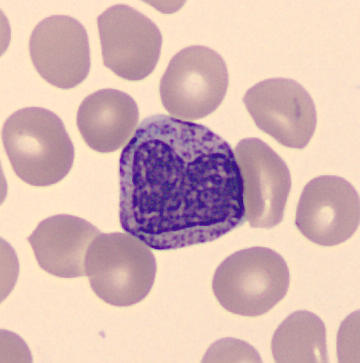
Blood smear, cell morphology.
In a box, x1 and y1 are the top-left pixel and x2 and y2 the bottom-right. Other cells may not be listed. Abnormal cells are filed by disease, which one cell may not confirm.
x1=116 y1=114 x2=246 y2=253: metamyelocyte